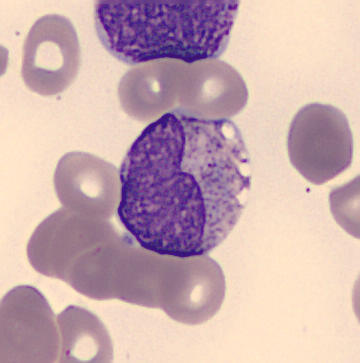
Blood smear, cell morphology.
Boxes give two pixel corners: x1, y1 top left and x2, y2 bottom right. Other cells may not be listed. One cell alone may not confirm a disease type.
Metamyelocyte: x1=112 y1=106 x2=254 y2=261